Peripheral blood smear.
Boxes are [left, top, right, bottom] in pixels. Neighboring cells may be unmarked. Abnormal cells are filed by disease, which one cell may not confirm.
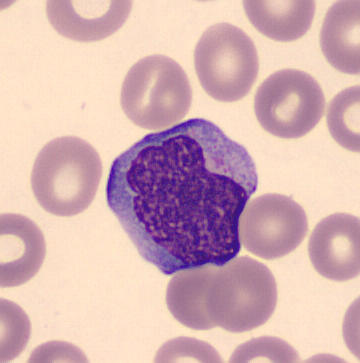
Large granular lymphocyte: [104, 116, 259, 275]